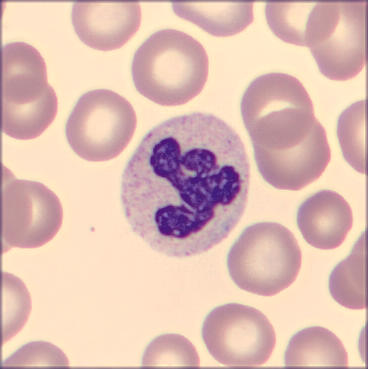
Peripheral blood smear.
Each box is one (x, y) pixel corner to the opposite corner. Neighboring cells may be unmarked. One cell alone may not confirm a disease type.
(120, 111) to (253, 260): neutrophil